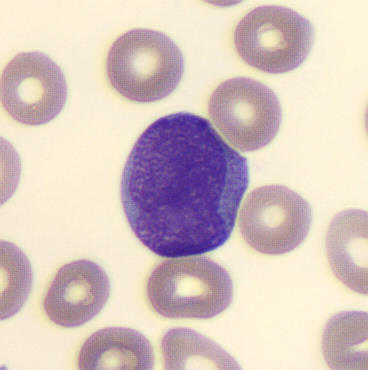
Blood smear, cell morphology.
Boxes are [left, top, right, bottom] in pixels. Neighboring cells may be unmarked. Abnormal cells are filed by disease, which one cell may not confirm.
Myeloblast: [117, 108, 253, 257]